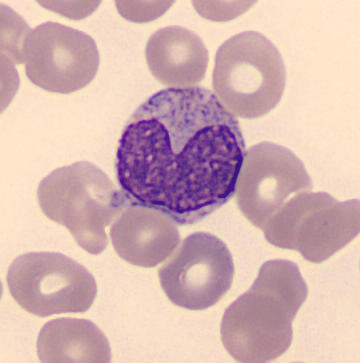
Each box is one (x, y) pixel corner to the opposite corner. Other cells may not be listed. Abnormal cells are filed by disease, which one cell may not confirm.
Microscope photo of a blood film.
(111, 84) to (246, 226): metamyelocyte